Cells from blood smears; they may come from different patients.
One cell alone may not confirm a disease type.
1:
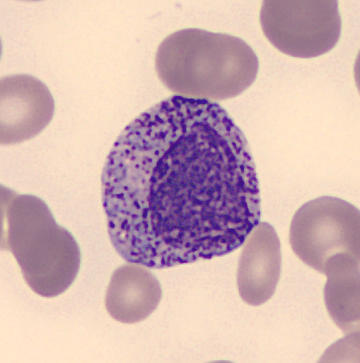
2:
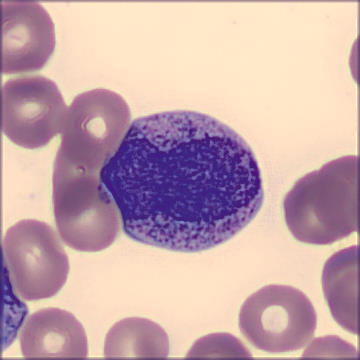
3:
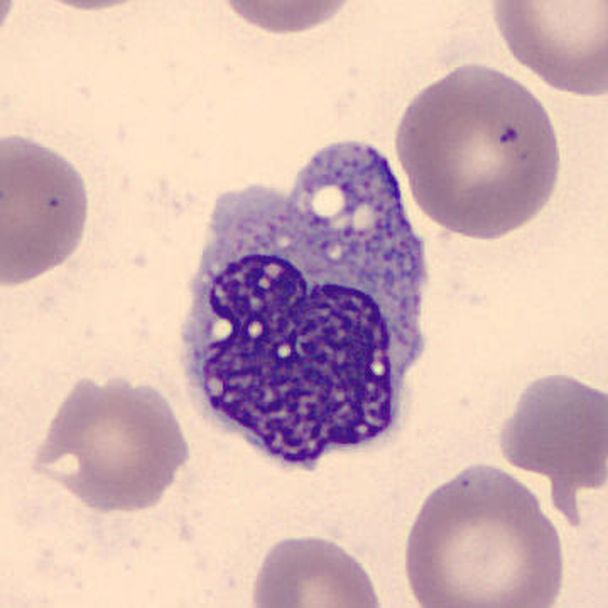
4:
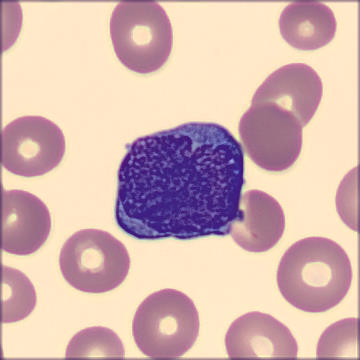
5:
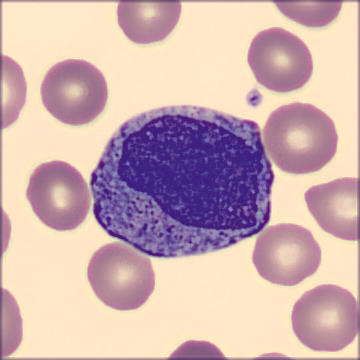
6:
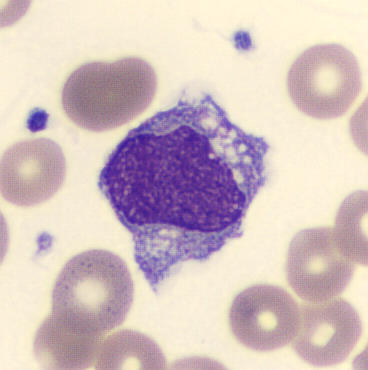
1: promyelocyte
2: acute promyelocytic leukemia (AML-M3) cell
3: monocyte
4: acute promyelocytic leukemia (AML-M3) cell
5: acute promyelocytic leukemia (AML-M3) cell
6: monocyte